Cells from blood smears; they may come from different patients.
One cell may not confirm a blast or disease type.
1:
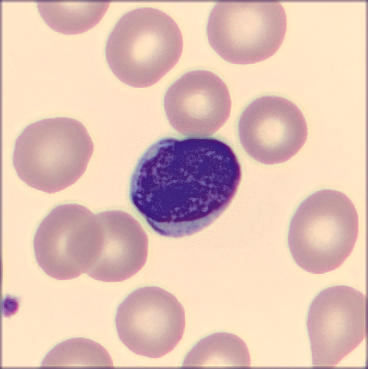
Chronic lymphocytic leukemia cell.
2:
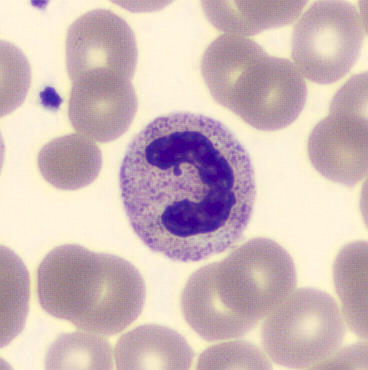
Neutrophil.